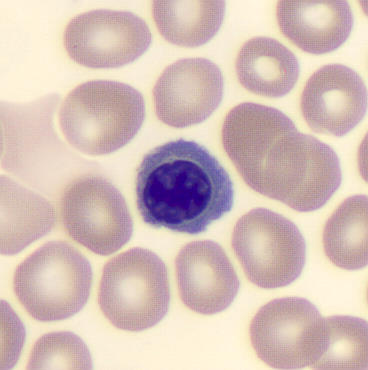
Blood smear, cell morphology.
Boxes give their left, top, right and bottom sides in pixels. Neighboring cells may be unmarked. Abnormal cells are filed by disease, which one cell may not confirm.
Erythroblast: left=133, top=136, right=235, bottom=236